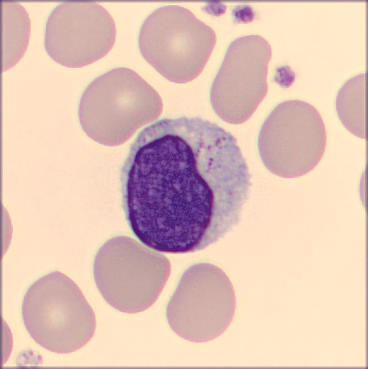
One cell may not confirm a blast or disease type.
Microscope photo of a blood film.
Large granular lymphocyte.